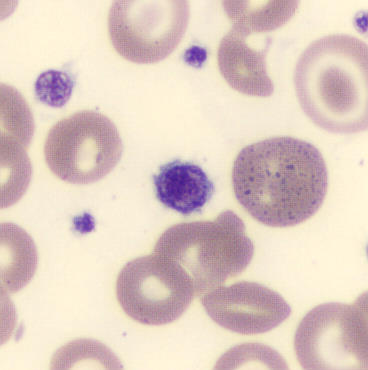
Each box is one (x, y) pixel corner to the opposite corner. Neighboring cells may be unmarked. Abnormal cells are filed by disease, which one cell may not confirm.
Blood smear, cell morphology.
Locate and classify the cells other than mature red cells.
Giant platelet: (17, 42) to (118, 135)
Giant platelet: (150, 157) to (213, 217)